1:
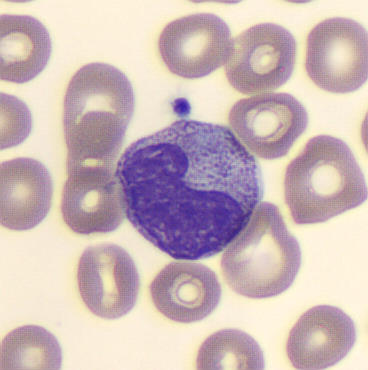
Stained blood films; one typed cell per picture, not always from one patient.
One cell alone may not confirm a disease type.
Metamyelocyte.
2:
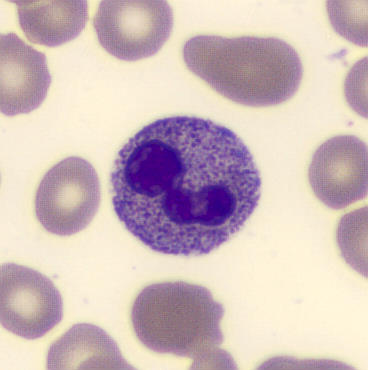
Neutrophil.
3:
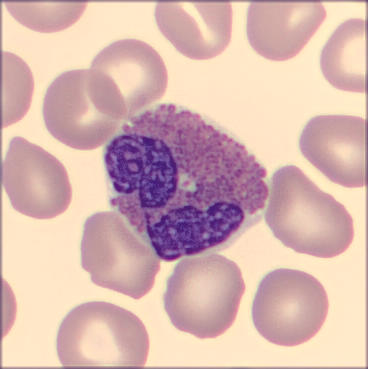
Eosinophil.